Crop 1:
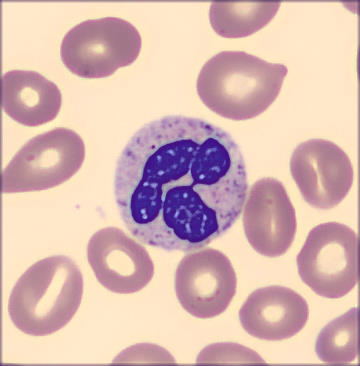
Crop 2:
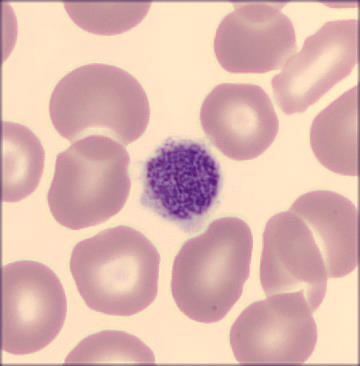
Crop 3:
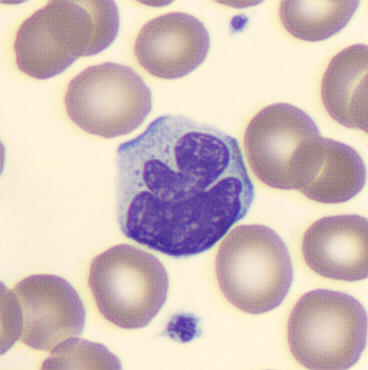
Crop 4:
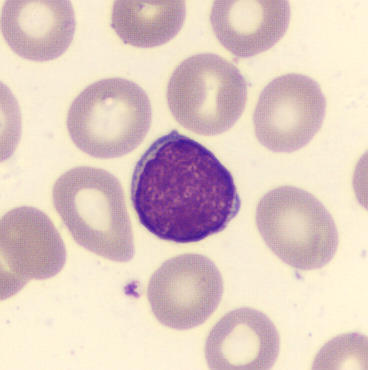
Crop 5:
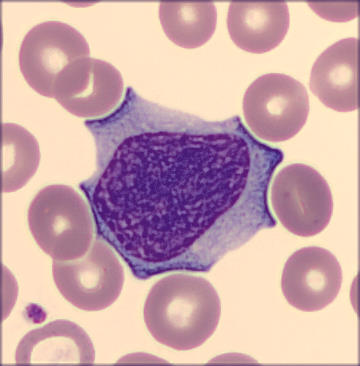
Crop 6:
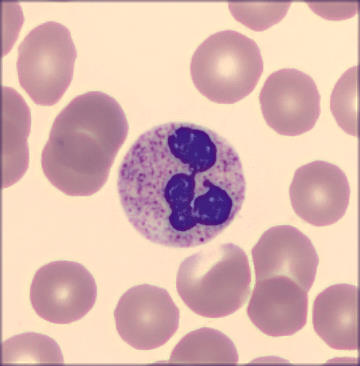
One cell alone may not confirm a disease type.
Separate pictures from peripheral blood smears.
Crop 1: neutrophil
Crop 2: giant platelet
Crop 3: large granular lymphocyte
Crop 4: lymphocyte
Crop 5: hyperbasophilic/activated lymphocyte
Crop 6: neutrophil